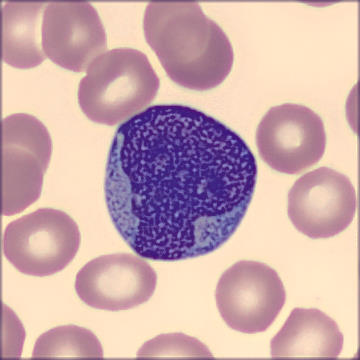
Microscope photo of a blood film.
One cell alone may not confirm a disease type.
Myeloblast.